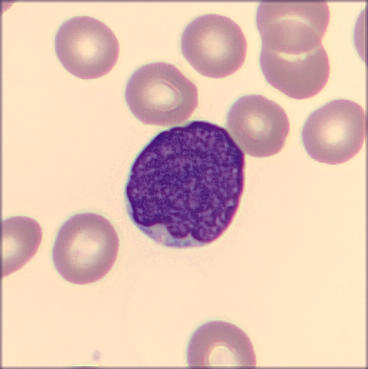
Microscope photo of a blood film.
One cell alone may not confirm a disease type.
Classified as a lymphoblast.